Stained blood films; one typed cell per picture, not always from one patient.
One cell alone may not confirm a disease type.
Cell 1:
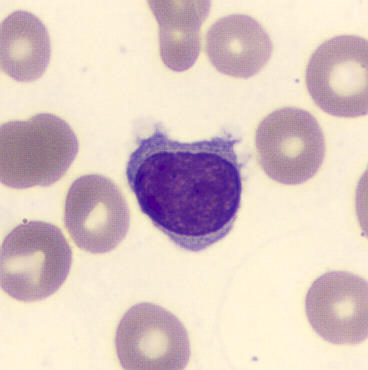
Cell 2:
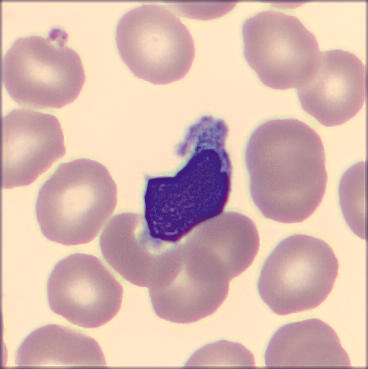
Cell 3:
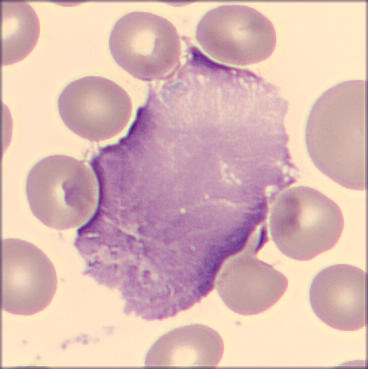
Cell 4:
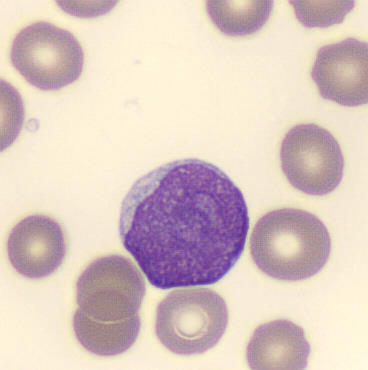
Cell 1: lymphocyte
Cell 2: large granular lymphocyte
Cell 3: lysed cell
Cell 4: undifferentiated blast